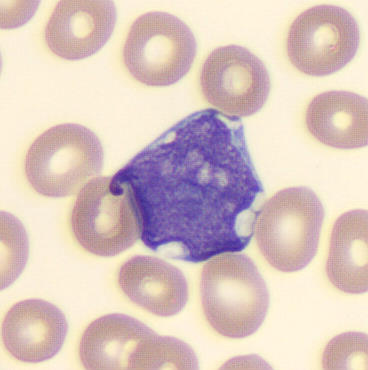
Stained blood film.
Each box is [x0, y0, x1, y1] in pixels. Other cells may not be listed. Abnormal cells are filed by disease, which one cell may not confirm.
Undifferentiated blast: [112, 104, 269, 265]